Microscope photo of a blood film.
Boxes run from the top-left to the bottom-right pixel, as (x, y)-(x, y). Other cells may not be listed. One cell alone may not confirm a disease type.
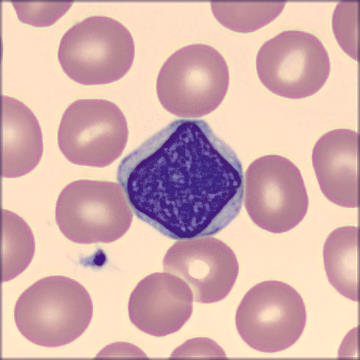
Chronic lymphocytic leukemia cell: (118, 117)-(245, 240)